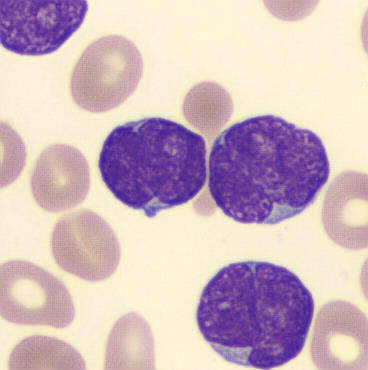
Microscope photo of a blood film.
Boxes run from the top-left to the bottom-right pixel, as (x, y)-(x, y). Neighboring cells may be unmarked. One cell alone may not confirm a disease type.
3 cells are marked: mantle cell lymphoma cell (3).
(95, 114)-(209, 217): mantle cell lymphoma cell
(194, 256)-(315, 368): mantle cell lymphoma cell
(204, 112)-(329, 227): mantle cell lymphoma cell